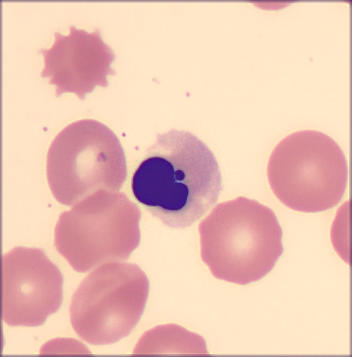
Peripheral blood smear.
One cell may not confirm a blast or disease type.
The cell is an erythroblast.